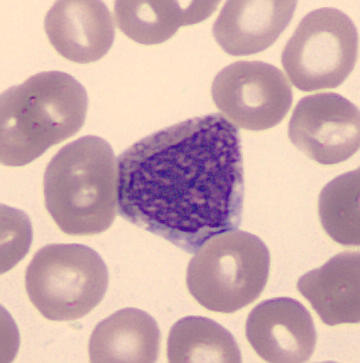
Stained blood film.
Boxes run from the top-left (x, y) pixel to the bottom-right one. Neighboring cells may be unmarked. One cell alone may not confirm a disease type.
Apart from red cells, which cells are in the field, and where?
Myelocyte: (114, 113) to (248, 254)